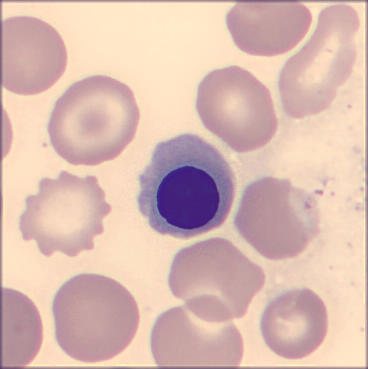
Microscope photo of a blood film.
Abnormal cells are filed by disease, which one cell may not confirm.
Cell type: erythroblast.